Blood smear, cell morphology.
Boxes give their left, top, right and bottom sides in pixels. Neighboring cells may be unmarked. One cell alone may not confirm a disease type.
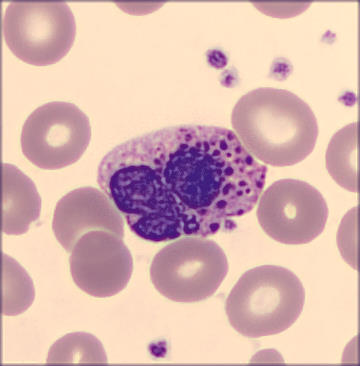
Basophil: left=98, top=121, right=265, bottom=243